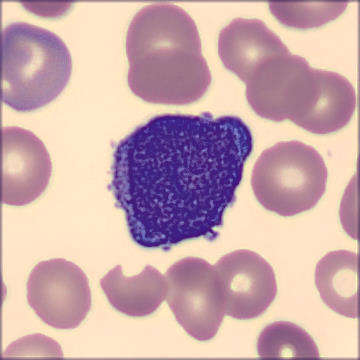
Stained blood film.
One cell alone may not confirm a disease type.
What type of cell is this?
Acute promyelocytic leukemia (AML-M3) cell.